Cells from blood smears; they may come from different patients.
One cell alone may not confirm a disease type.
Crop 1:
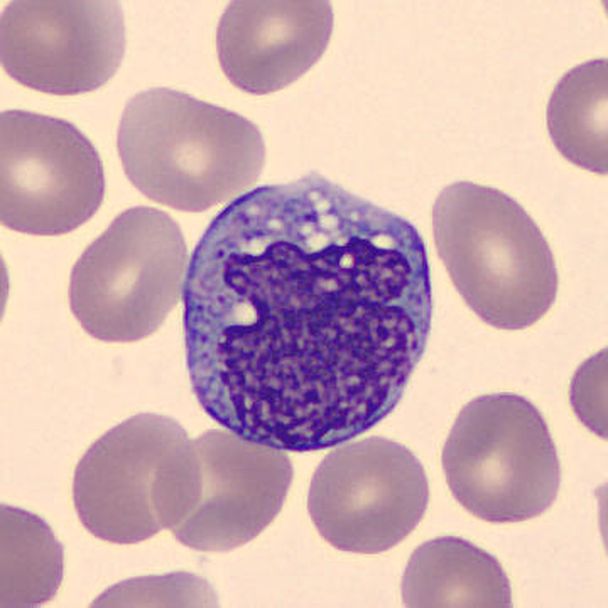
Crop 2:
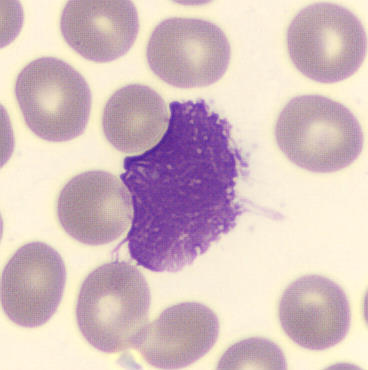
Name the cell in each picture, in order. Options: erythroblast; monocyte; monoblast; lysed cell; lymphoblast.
Crop 1: monocyte
Crop 2: lysed cell